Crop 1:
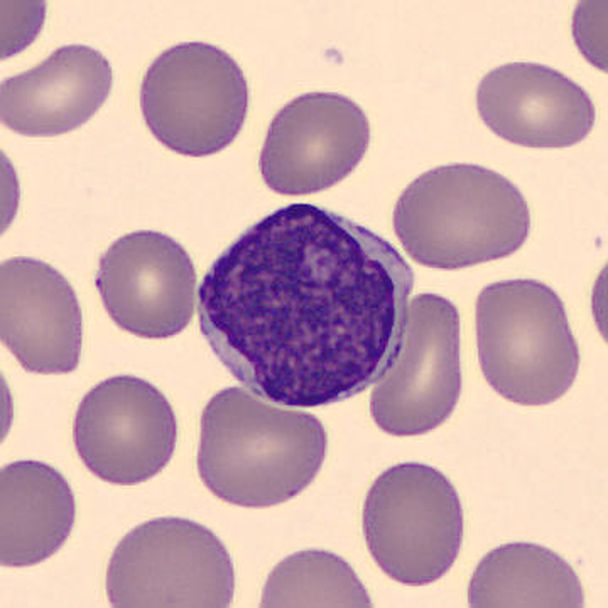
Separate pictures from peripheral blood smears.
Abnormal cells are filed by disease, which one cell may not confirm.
Marginal zone lymphoma cell.
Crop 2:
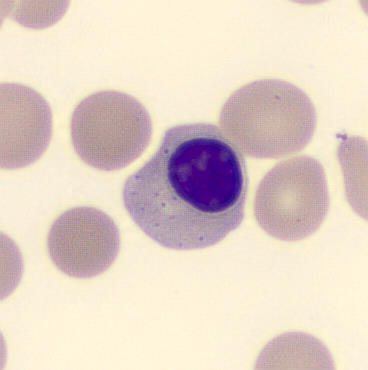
Erythroblast.
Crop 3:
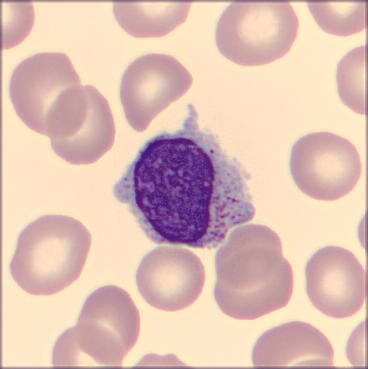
Large granular lymphocyte.